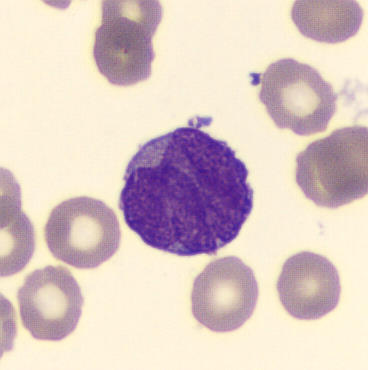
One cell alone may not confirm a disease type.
Blood smear, cell morphology.
The cell is an acute promyelocytic leukemia (AML-M3) cell.